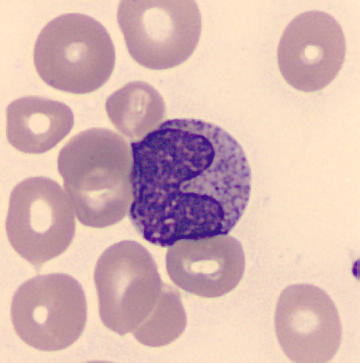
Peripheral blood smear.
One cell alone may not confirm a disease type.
This is a metamyelocyte.